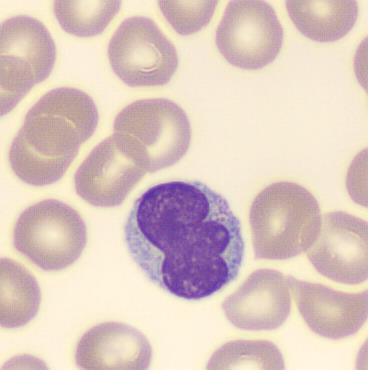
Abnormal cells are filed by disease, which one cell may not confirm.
Microscope photo of a blood film.
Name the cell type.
This is a large granular lymphocyte.